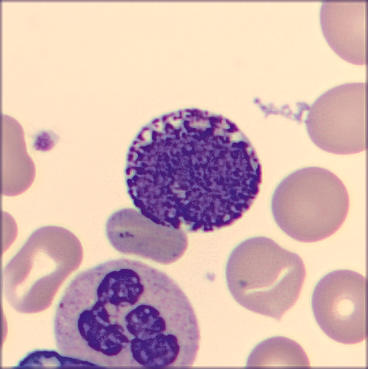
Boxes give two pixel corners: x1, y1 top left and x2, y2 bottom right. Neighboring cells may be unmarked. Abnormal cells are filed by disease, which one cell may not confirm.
Peripheral blood smear.
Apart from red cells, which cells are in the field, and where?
Neutrophil: x1=44 y1=234 x2=211 y2=369
Basophil: x1=122 y1=103 x2=263 y2=234